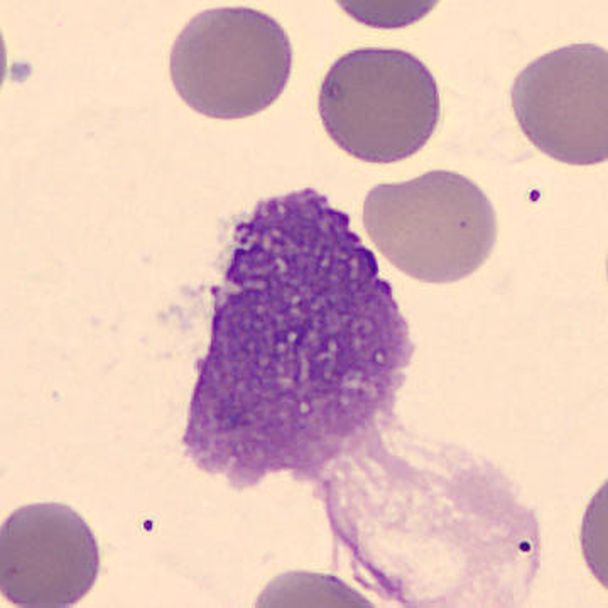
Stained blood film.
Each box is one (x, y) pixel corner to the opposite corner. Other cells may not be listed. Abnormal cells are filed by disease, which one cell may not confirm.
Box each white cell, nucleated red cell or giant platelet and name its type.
Lysed cell: (178, 187) to (415, 486)